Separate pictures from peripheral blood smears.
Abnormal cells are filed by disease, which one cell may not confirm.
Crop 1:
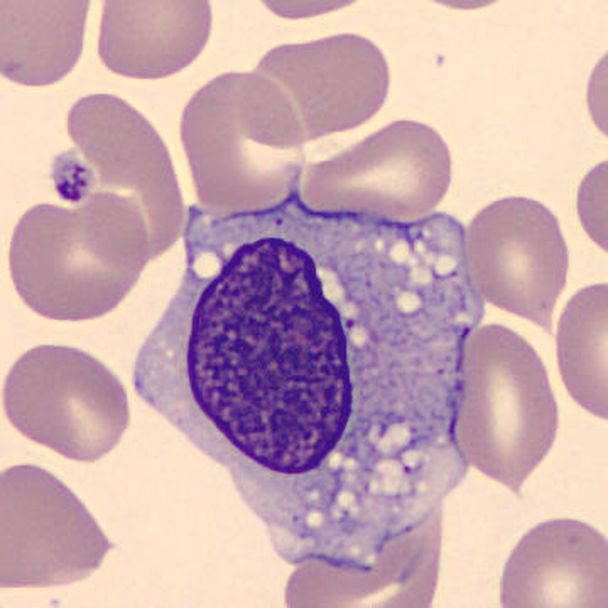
Monocyte.
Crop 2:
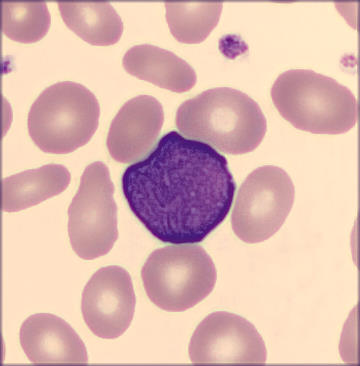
Lymphoblast.